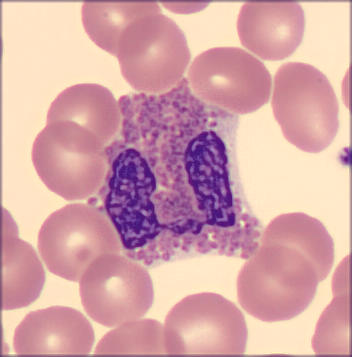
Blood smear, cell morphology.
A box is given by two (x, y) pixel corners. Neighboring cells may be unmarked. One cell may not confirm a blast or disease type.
(100, 77)-(261, 268): eosinophil